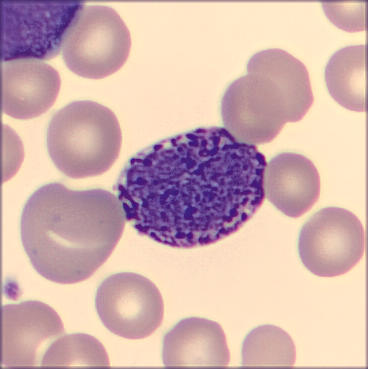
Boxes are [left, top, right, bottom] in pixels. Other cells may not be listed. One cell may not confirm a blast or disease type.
Peripheral blood smear.
Basophil: [115, 123, 268, 251]